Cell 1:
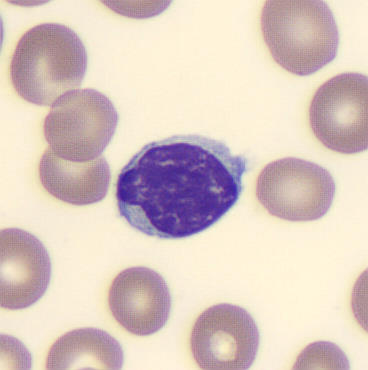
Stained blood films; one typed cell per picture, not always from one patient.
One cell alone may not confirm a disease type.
Chronic lymphocytic leukemia cell.
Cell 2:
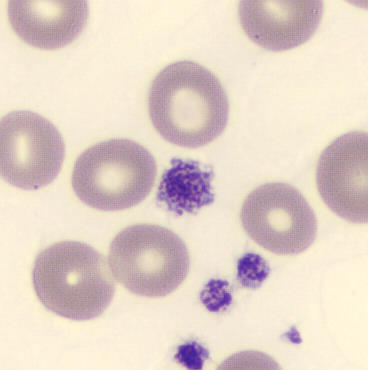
Giant platelet.